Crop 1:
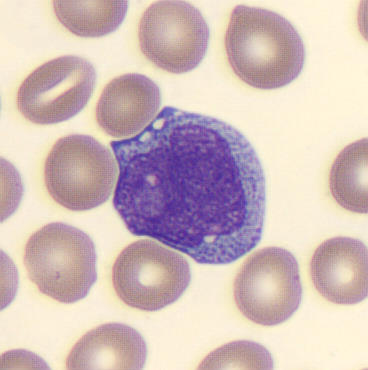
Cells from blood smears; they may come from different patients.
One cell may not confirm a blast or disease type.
Myeloblast.
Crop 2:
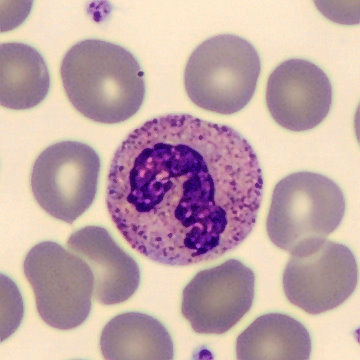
Neutrophil.
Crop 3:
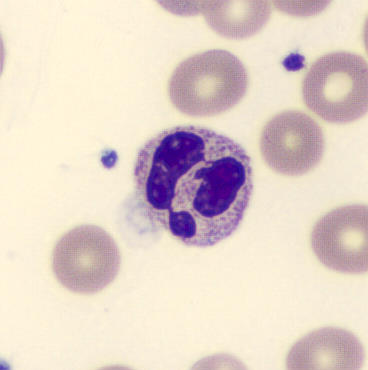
Neutrophil.
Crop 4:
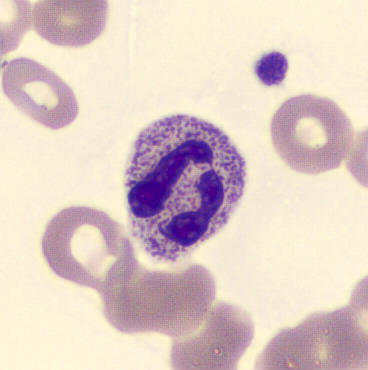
Neutrophil.
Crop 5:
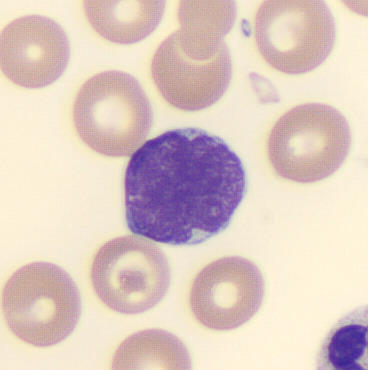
Lymphoblast.
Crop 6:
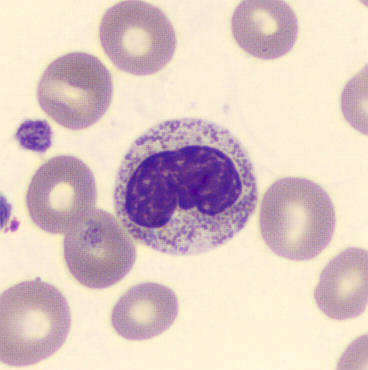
Metamyelocyte.